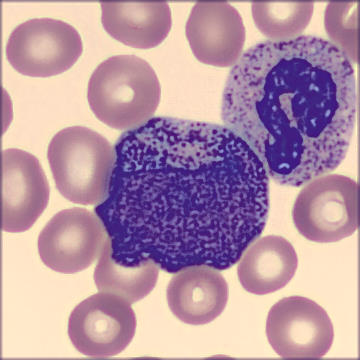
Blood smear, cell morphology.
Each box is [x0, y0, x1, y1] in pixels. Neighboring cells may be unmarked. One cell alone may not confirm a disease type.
[91, 113, 271, 273]: promyelocyte